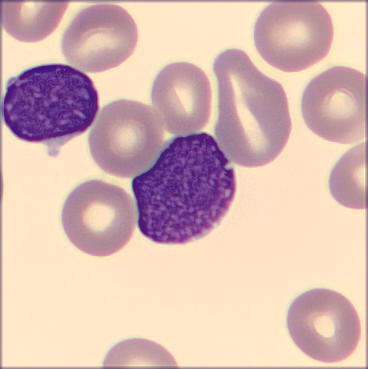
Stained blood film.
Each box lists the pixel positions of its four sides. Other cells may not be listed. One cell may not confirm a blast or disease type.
left=1, top=62, right=98, bottom=152: lymphoblast
left=130, top=132, right=237, bottom=245: lymphoblast